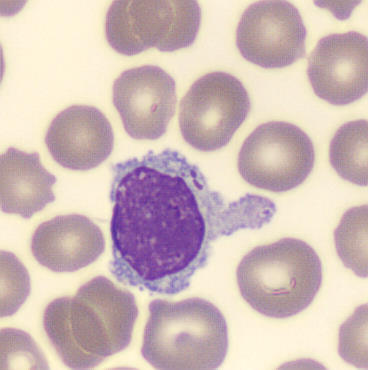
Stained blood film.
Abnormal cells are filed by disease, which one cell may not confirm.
Cell type: large granular lymphocyte.